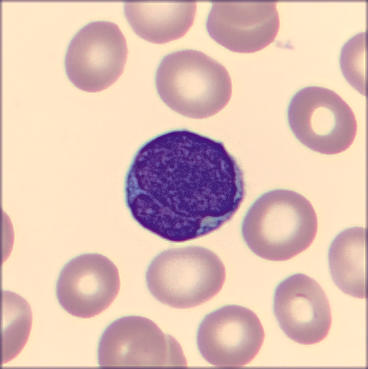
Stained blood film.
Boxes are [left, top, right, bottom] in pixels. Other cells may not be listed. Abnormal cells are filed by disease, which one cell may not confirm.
Lymphoblast: [122, 127, 246, 242]